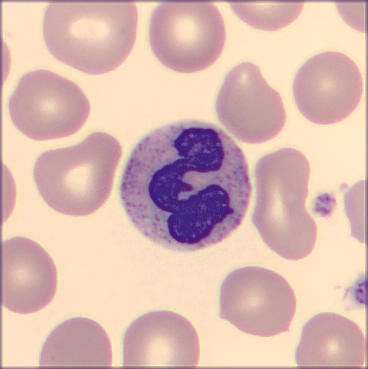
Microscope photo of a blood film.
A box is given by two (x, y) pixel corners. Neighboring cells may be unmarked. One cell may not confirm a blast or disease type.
(118, 118)-(253, 253): neutrophil